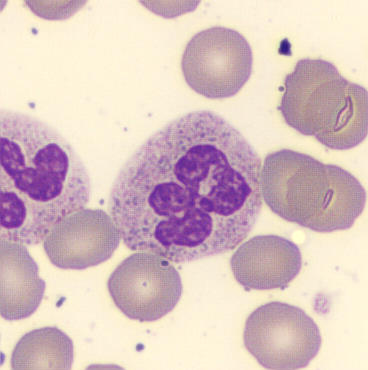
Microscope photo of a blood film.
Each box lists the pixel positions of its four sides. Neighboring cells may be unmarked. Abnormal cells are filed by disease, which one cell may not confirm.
Neutrophil: left=109, top=110, right=266, bottom=265